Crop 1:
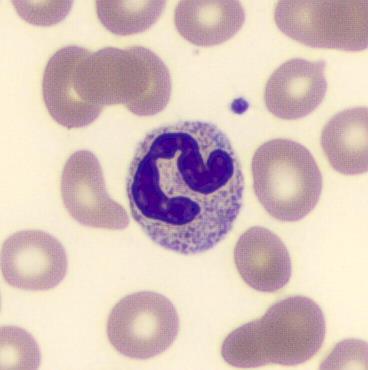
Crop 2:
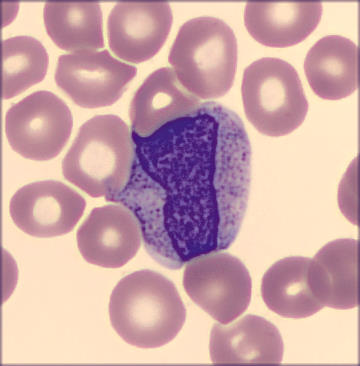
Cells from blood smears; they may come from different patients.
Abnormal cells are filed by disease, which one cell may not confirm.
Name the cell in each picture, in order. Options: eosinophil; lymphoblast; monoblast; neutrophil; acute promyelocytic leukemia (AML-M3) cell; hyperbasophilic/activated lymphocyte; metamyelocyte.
Crop 1: neutrophil
Crop 2: metamyelocyte